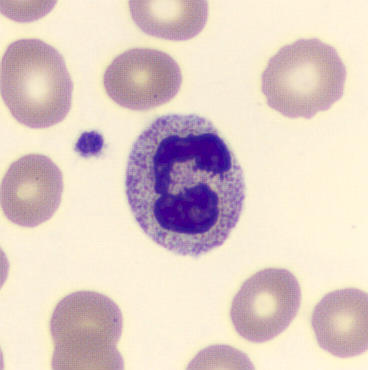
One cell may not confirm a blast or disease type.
Blood smear, cell morphology.
Neutrophil.